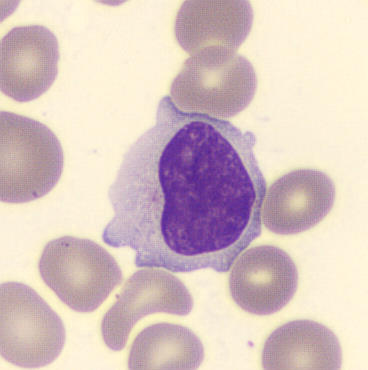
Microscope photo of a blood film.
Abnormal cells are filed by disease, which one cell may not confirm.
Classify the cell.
Hyperbasophilic/activated lymphocyte.